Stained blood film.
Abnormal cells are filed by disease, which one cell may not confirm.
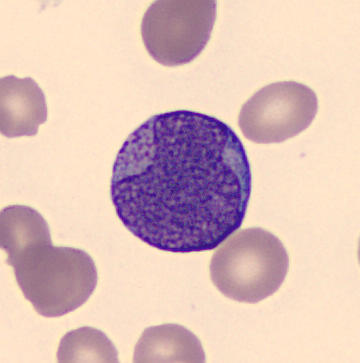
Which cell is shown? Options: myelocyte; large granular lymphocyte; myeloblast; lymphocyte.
Myeloblast.